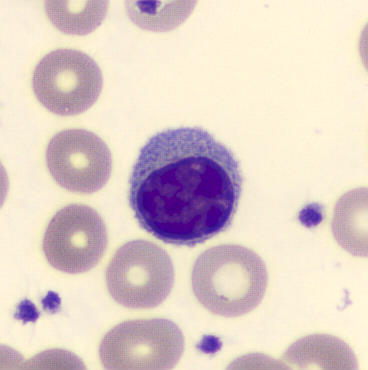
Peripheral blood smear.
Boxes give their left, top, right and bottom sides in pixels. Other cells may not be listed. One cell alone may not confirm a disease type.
Lymphocyte: left=127, top=123, right=244, bottom=248